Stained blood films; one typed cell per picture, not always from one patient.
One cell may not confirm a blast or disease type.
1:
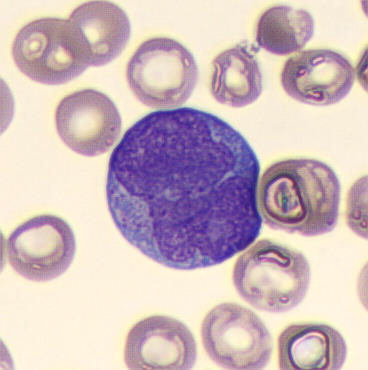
Acute promyelocytic leukemia (AML-M3) cell.
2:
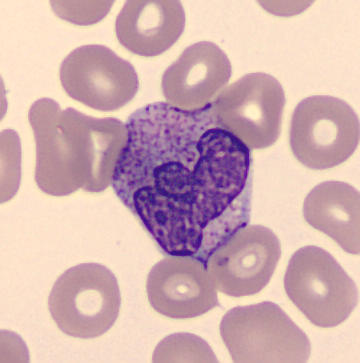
Metamyelocyte.
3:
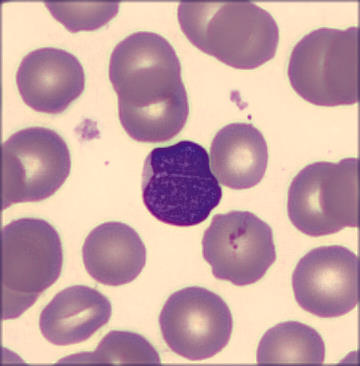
Follicular lymphoma cell.